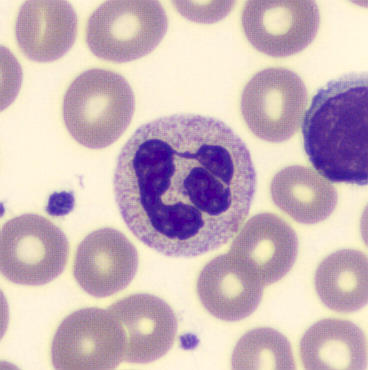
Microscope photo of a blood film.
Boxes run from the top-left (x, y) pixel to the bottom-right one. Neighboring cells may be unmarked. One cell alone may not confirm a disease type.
Neutrophil: (113, 108) to (259, 259)